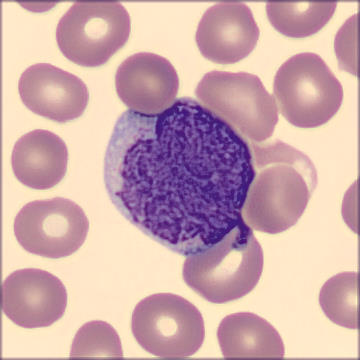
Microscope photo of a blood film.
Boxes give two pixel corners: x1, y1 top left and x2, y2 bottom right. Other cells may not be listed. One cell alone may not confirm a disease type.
x1=101 y1=96 x2=256 y2=258: acute promyelocytic leukemia (AML-M3) cell